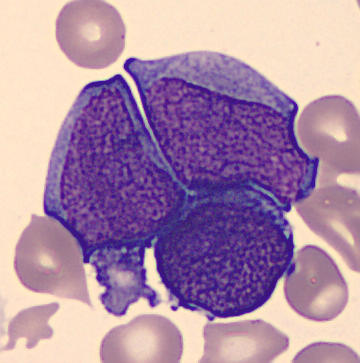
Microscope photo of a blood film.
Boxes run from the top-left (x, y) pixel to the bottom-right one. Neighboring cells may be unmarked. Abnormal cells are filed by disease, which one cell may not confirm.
Myeloblast: (48, 77) to (169, 294)
Myeloblast: (126, 53) to (330, 157)
Myeloblast: (155, 184) to (307, 312)
3 cells are marked: myeloblast (3).